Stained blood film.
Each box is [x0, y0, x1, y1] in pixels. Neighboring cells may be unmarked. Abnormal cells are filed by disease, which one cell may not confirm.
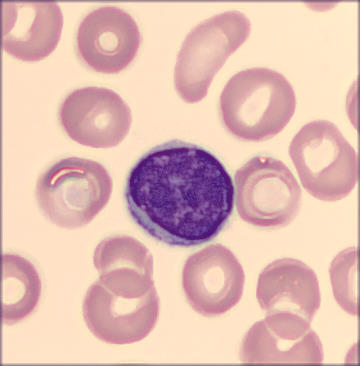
[123, 137, 234, 249]: chronic lymphocytic leukemia cell